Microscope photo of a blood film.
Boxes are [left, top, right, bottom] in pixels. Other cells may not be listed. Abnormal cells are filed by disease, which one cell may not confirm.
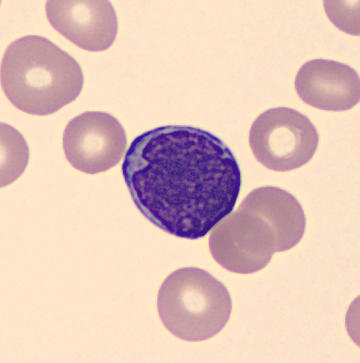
[121, 122, 242, 240]: lymphoblast